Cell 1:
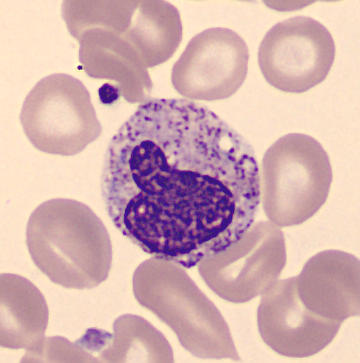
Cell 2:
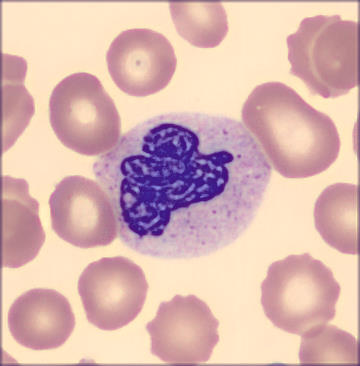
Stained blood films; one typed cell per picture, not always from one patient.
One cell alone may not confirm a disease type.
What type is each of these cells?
Cell 1: metamyelocyte
Cell 2: neutrophil